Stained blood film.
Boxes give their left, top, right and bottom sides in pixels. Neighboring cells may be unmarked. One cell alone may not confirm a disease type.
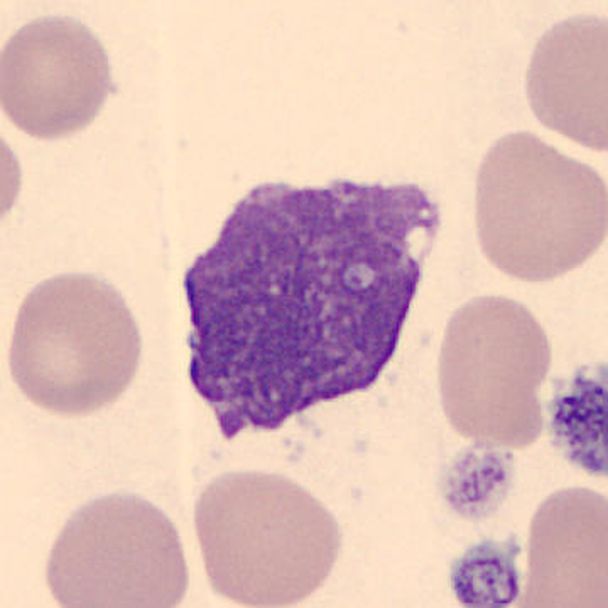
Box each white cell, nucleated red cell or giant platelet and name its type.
Lysed cell: left=181, top=179, right=438, bottom=437